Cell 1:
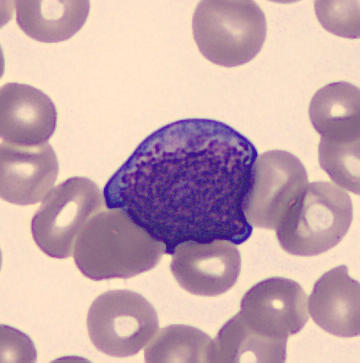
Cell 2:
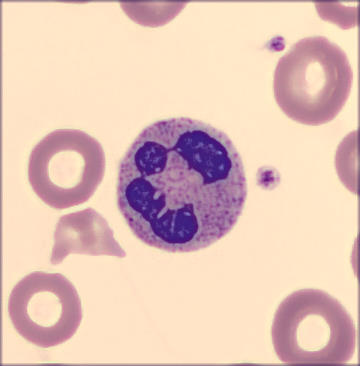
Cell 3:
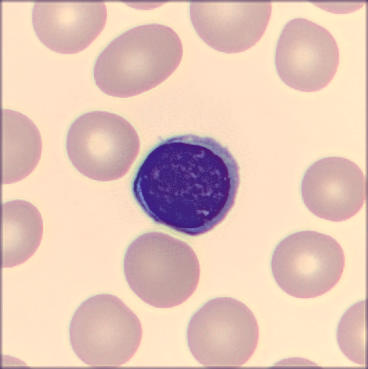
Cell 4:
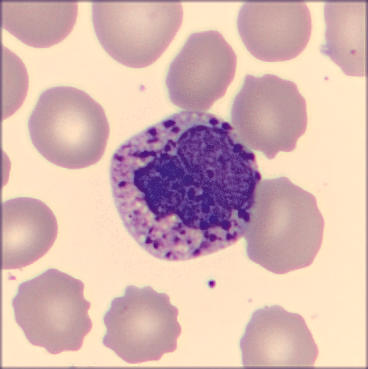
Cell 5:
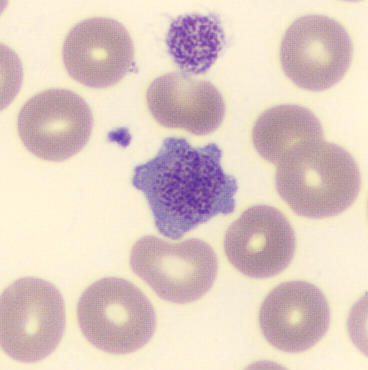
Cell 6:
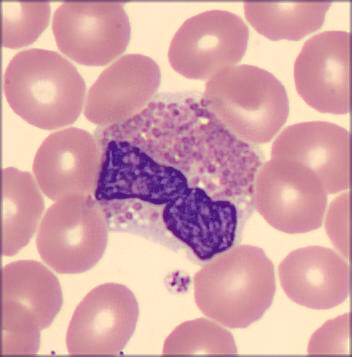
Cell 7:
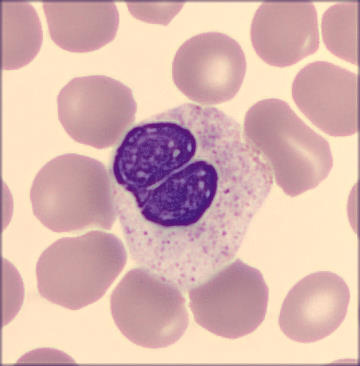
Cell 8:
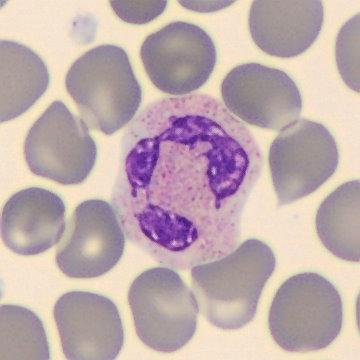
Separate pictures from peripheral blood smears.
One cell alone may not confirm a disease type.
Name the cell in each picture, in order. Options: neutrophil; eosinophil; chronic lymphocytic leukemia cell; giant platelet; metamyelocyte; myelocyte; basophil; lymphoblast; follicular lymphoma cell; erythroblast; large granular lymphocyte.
Cell 1: lymphoblast
Cell 2: neutrophil
Cell 3: chronic lymphocytic leukemia cell
Cell 4: basophil
Cell 5: giant platelet
Cell 6: eosinophil
Cell 7: neutrophil
Cell 8: neutrophil